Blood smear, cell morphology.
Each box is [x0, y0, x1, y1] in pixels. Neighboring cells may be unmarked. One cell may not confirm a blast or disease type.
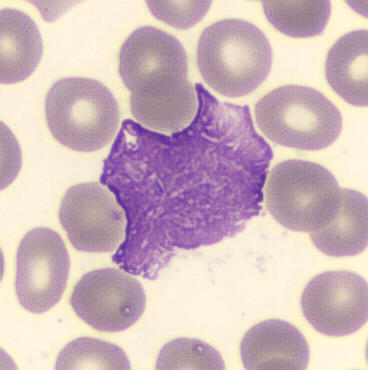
Lysed cell: [96, 80, 274, 282]